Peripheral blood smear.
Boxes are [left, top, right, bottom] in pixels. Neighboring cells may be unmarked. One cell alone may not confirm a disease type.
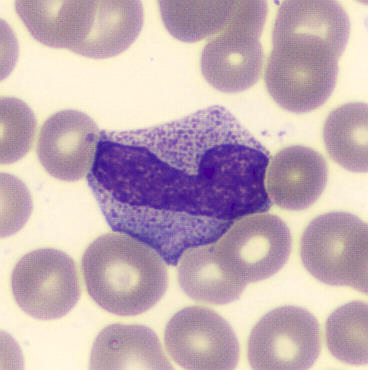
Metamyelocyte: [85, 103, 274, 268]